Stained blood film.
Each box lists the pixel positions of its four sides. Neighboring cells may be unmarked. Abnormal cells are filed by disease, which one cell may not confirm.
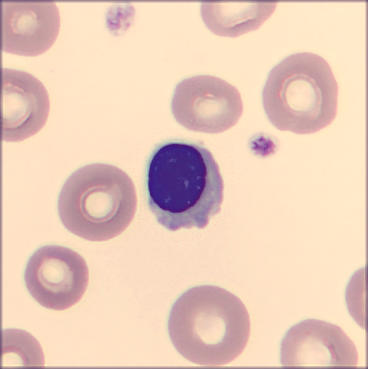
Erythroblast: left=143, top=137, right=225, bottom=232